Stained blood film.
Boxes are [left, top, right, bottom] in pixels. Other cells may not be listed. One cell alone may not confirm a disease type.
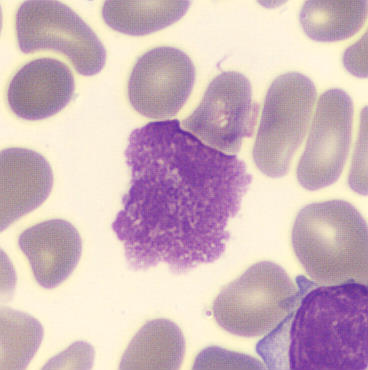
[110, 116, 250, 276]: lysed cell